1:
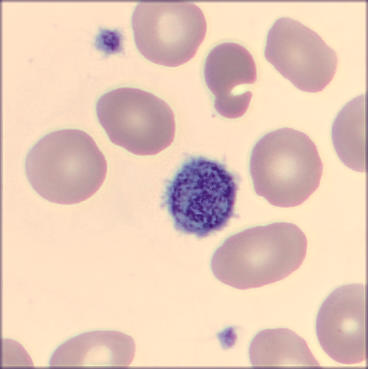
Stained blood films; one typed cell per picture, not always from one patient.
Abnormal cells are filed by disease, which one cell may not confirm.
Giant platelet.
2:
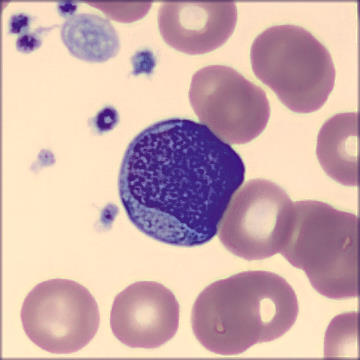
Myeloblast.
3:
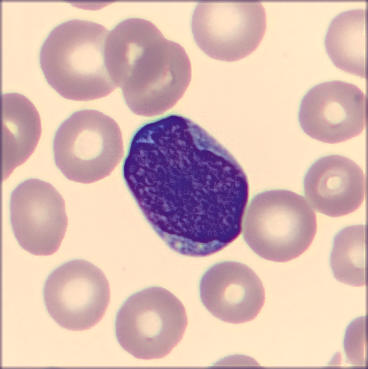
Lymphoblast.
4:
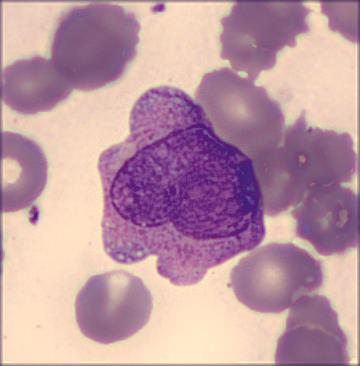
Acute promyelocytic leukemia (AML-M3) cell.